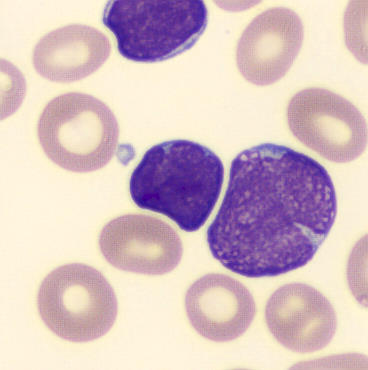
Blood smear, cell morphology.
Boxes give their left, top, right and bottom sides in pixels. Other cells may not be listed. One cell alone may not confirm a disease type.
Mantle cell lymphoma cell: left=126, top=136, right=227, bottom=230
Mantle cell lymphoma cell: left=207, top=140, right=337, bottom=279